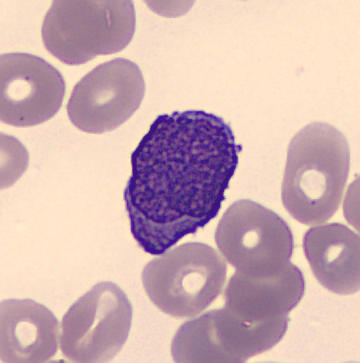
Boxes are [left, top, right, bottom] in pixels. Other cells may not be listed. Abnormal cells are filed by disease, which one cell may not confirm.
Peripheral blood smear.
[123, 105, 240, 256]: acute promyelocytic leukemia (AML-M3) cell